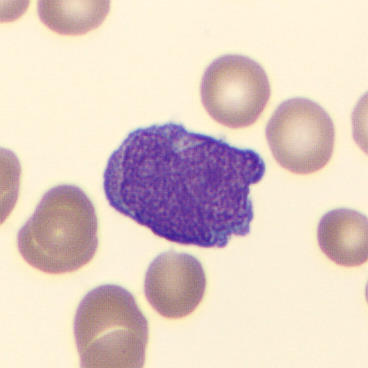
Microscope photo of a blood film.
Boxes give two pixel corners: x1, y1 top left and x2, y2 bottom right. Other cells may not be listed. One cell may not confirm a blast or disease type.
Acute promyelocytic leukemia (AML-M3) cell: x1=98 y1=117 x2=264 y2=251